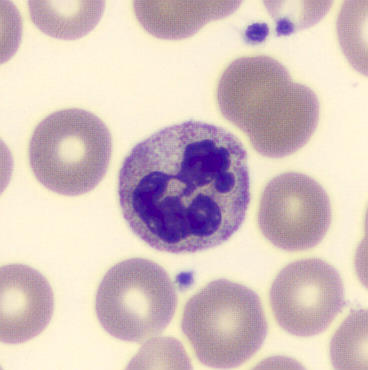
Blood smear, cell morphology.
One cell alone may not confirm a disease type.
Cell type: neutrophil.